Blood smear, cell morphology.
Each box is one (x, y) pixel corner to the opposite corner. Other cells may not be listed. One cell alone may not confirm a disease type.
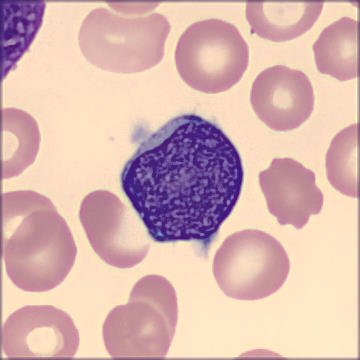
Undifferentiated blast: (120, 112) to (246, 255)